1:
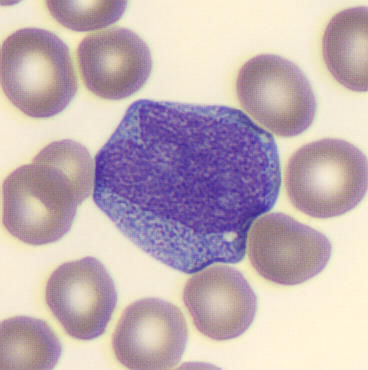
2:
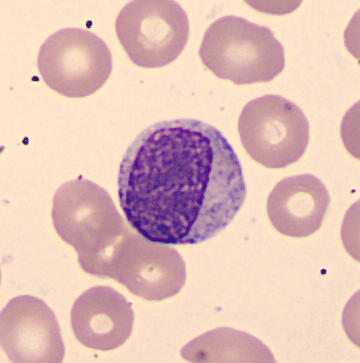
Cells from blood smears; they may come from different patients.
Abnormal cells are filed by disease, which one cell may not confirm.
1: monoblast
2: myelocyte